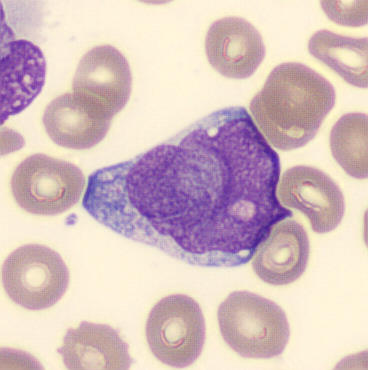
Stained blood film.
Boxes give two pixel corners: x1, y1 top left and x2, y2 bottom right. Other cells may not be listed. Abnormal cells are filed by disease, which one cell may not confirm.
Myeloblast: x1=78 y1=102 x2=290 y2=273